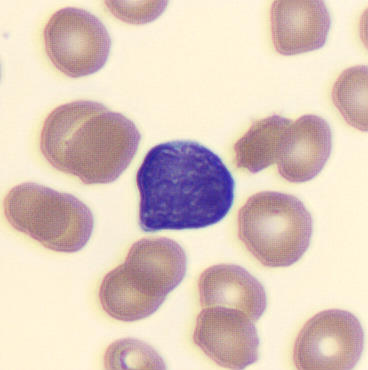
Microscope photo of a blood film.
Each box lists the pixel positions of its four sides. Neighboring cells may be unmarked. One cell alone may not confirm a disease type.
left=133, top=134, right=237, bottom=234: lymphoblast